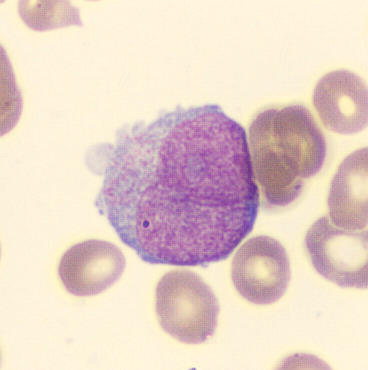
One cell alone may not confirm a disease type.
Blood smear, cell morphology.
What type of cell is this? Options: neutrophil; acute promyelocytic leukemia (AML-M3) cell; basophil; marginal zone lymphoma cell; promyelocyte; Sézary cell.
This is an acute promyelocytic leukemia (AML-M3) cell.